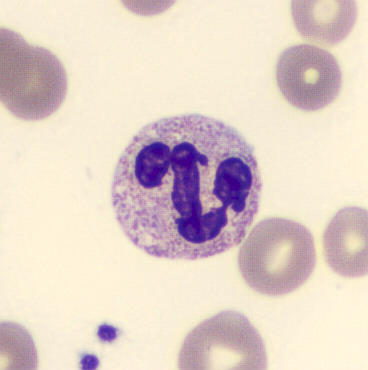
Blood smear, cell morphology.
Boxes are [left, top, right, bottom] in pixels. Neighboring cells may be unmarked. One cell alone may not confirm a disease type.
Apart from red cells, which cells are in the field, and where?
Neutrophil: [109, 110, 264, 263]